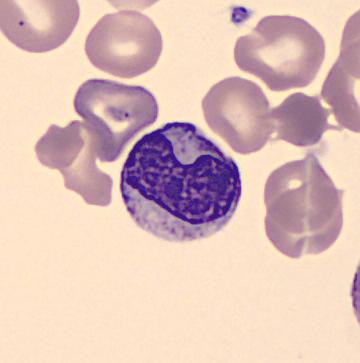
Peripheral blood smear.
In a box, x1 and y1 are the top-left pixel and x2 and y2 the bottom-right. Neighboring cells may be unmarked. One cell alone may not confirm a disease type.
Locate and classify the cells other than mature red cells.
Metamyelocyte: x1=117 y1=120 x2=243 y2=245